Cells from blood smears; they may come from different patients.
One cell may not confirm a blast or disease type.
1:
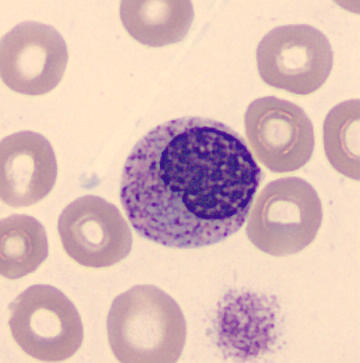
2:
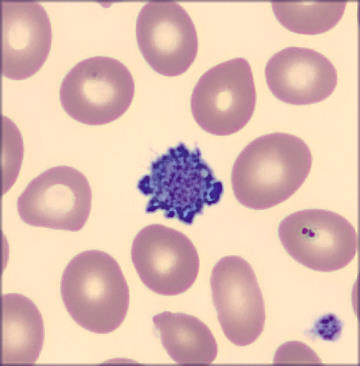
1: myelocyte
2: giant platelet